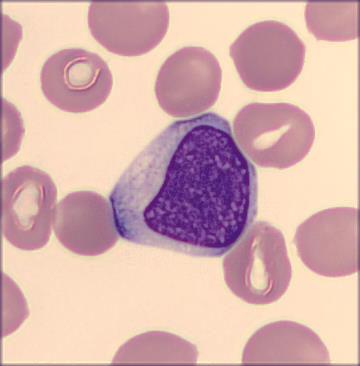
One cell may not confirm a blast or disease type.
Peripheral blood smear.
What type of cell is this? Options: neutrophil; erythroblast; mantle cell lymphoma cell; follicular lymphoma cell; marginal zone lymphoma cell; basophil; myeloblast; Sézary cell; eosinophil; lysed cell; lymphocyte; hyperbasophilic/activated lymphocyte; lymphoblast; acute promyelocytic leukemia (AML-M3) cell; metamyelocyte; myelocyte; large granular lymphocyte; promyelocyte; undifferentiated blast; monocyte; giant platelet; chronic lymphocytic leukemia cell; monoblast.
This is a hyperbasophilic/activated lymphocyte.